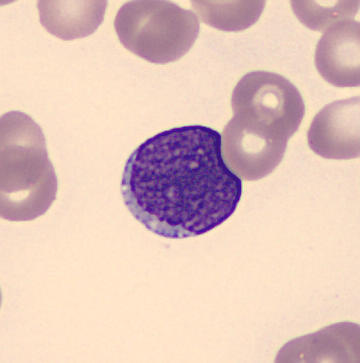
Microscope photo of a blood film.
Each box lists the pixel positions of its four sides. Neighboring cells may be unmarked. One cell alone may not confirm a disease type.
Lymphoblast: left=119, top=123, right=242, bottom=241